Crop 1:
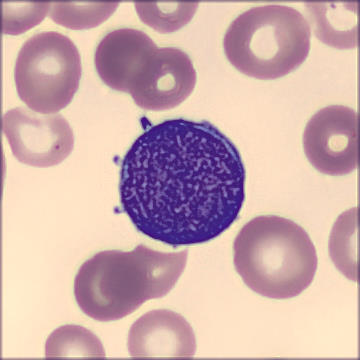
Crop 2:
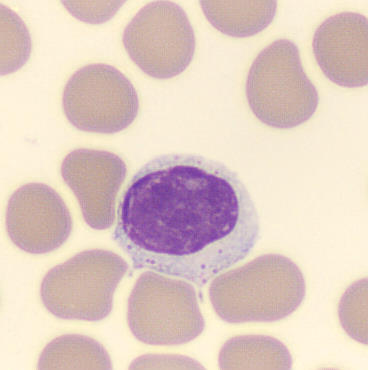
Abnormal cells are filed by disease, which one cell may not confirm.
Stained blood films; one typed cell per picture, not always from one patient.
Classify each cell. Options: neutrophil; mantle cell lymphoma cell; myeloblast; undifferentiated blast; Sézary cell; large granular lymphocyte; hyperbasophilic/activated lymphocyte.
Crop 1: undifferentiated blast
Crop 2: large granular lymphocyte